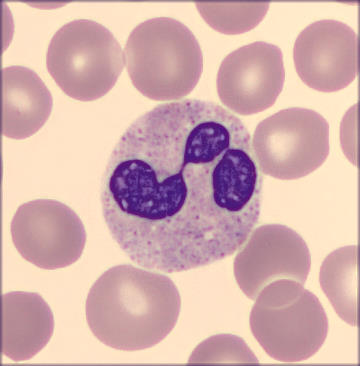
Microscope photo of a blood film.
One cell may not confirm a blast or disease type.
Neutrophil.